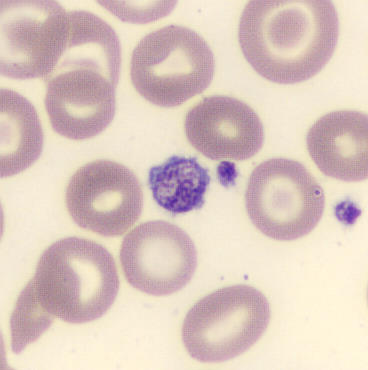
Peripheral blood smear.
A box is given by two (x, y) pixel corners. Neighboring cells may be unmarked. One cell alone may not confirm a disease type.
Giant platelet: (138, 147)-(206, 222)